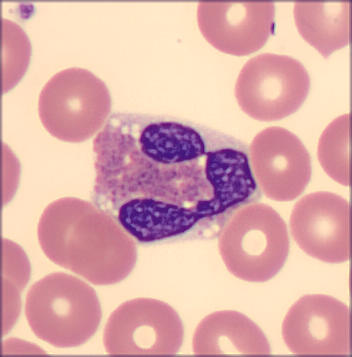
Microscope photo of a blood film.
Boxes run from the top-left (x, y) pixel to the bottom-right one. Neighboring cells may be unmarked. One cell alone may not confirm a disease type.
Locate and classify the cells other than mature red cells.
Eosinophil: (91, 107) to (256, 247)